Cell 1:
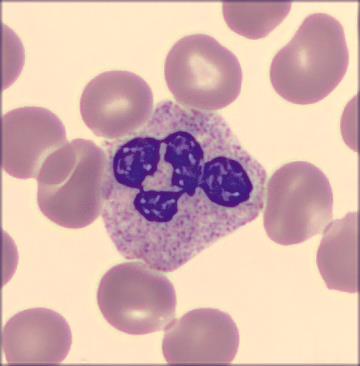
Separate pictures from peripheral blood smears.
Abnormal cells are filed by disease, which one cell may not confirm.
Neutrophil.
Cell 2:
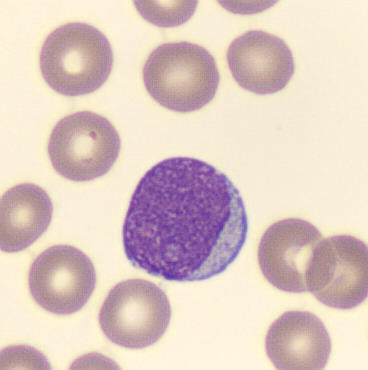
Undifferentiated blast.